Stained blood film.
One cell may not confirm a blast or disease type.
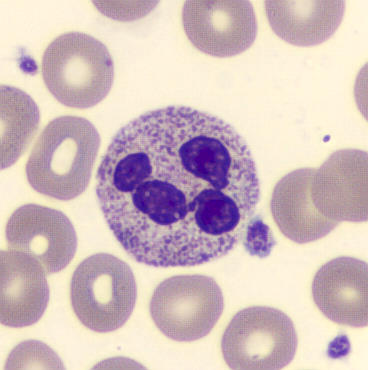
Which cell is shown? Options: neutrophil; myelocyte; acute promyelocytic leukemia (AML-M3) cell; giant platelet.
This is a neutrophil.